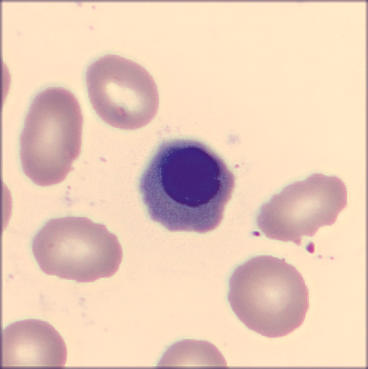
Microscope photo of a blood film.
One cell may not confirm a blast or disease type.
This is an erythroblast.